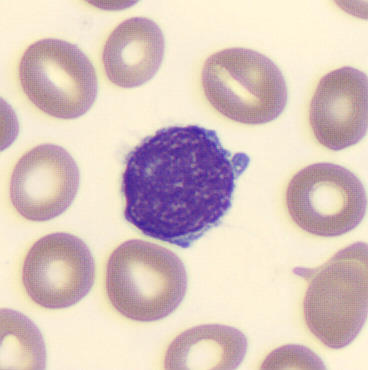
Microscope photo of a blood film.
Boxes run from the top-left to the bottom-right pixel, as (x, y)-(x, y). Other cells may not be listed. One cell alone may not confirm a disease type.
Lymphocyte: (117, 119)-(244, 251)